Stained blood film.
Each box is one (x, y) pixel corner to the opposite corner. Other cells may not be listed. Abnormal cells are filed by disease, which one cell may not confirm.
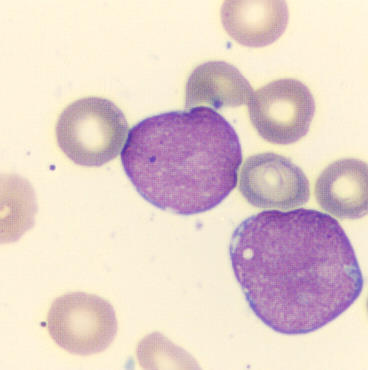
Lymphoblast: (122, 104) to (244, 217)
Lymphoblast: (226, 208) to (363, 335)